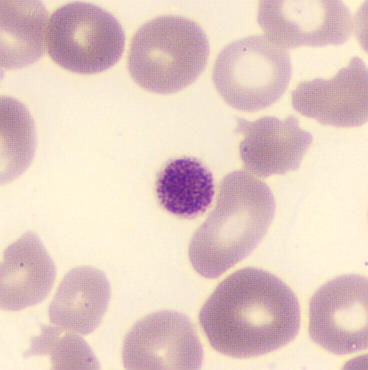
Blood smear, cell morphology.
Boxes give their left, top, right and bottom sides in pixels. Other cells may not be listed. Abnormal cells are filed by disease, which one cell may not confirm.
Giant platelet: left=153, top=155, right=215, bottom=219